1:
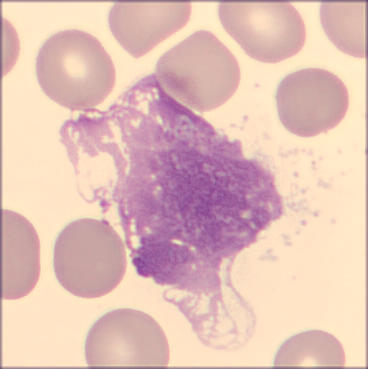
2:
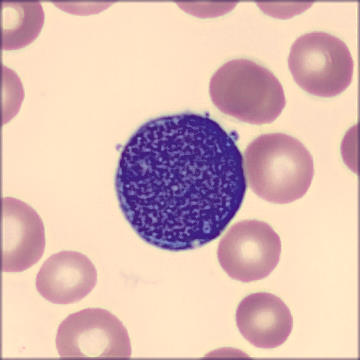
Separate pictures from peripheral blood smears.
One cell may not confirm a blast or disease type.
1: lysed cell
2: acute promyelocytic leukemia (AML-M3) cell